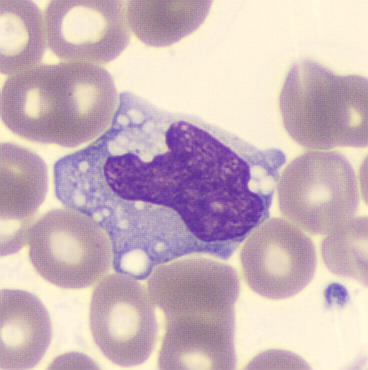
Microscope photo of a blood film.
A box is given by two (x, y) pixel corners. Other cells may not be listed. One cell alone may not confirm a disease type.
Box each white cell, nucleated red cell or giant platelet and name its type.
Monocyte: (53, 91)-(280, 279)